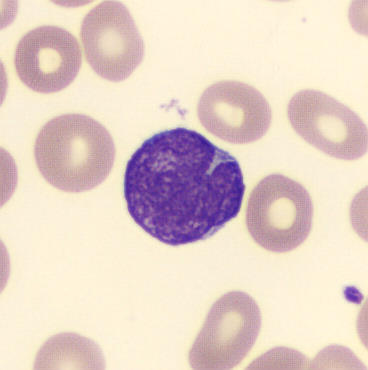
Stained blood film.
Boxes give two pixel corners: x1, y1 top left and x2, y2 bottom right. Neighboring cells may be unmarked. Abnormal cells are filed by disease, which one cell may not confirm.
Mantle cell lymphoma cell: x1=120 y1=126 x2=247 y2=248